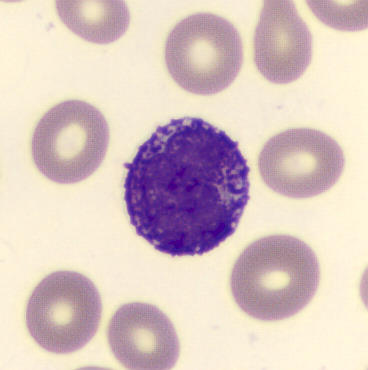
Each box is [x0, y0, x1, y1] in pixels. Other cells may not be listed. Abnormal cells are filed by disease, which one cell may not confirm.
Blood smear, cell morphology.
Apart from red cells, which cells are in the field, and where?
Basophil: [121, 114, 253, 260]